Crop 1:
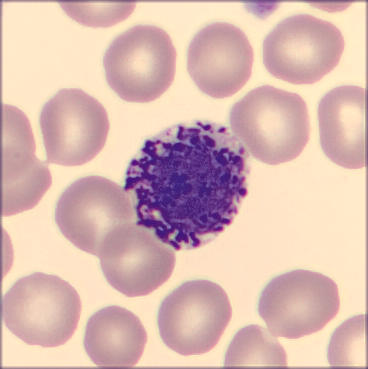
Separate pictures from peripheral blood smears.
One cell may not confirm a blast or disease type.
Basophil.
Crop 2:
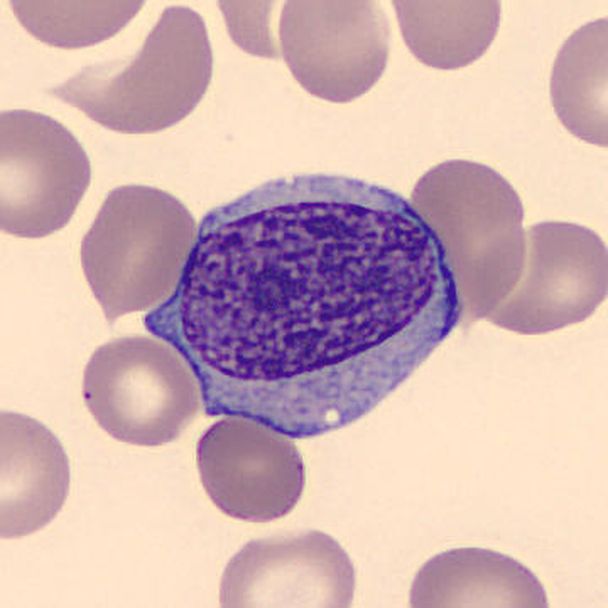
Monoblast.
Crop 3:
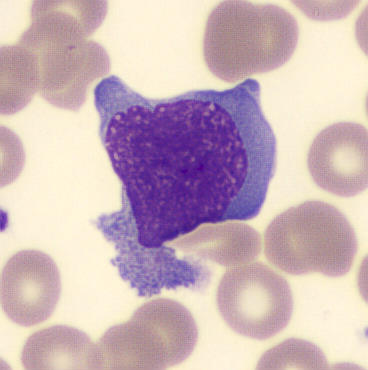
Hyperbasophilic/activated lymphocyte.
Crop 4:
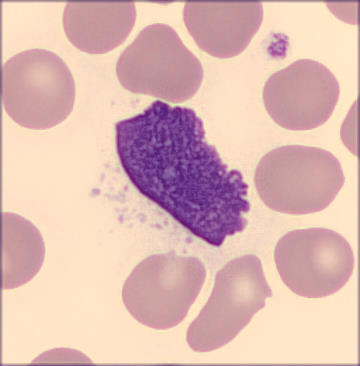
Lysed cell.
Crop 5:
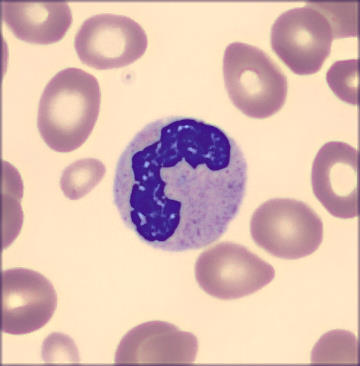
Neutrophil.
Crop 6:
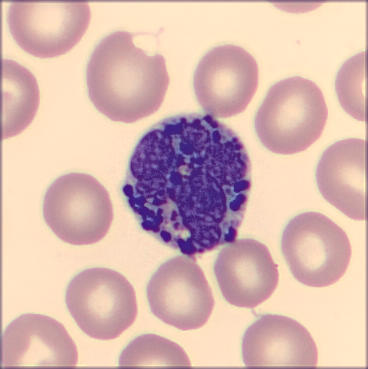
Basophil.
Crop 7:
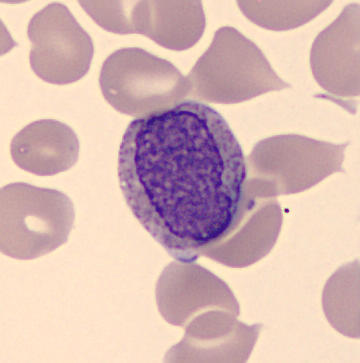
Myelocyte.
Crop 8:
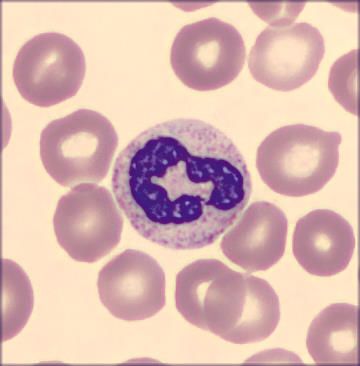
Neutrophil.